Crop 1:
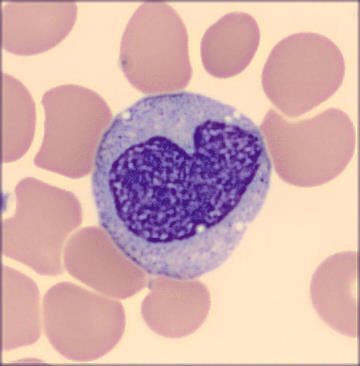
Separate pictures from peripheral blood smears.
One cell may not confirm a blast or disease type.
Monocyte.
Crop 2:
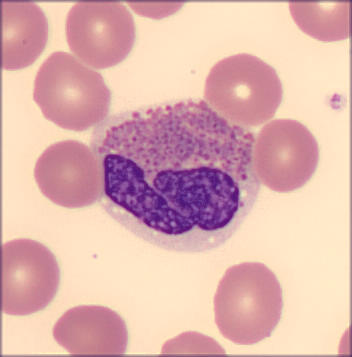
Eosinophil.